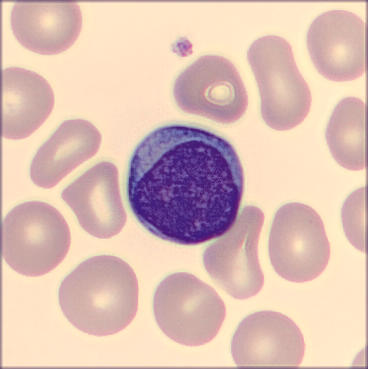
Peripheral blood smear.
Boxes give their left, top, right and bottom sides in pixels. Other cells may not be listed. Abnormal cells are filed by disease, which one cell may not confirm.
left=123, top=121, right=246, bottom=246: chronic lymphocytic leukemia cell